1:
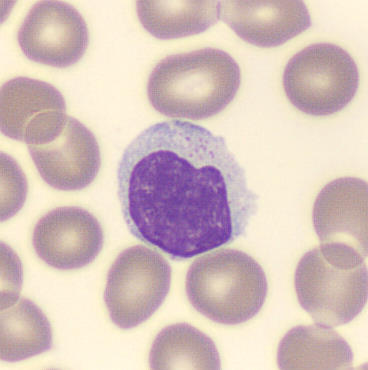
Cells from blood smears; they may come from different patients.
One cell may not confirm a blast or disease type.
Large granular lymphocyte.
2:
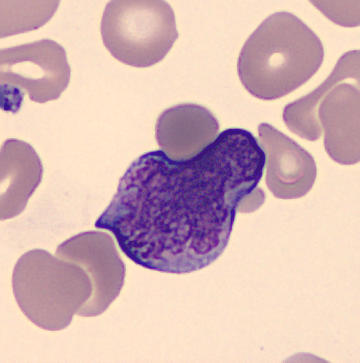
Myeloblast.